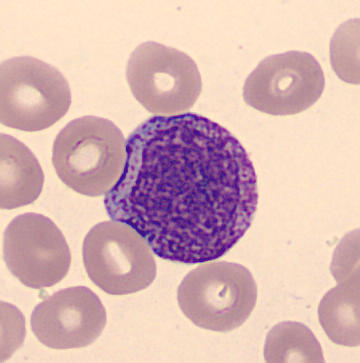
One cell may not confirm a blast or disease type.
Stained blood film.
Classified as a promyelocyte.